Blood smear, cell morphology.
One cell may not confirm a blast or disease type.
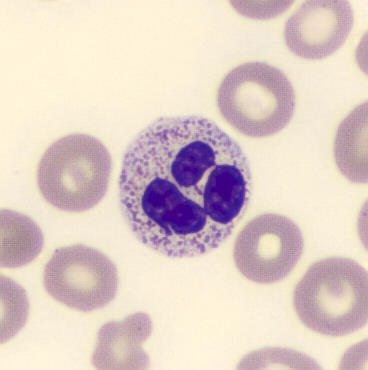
Neutrophil.